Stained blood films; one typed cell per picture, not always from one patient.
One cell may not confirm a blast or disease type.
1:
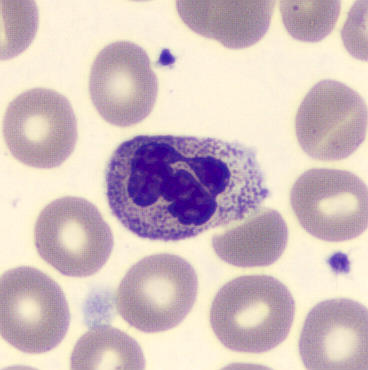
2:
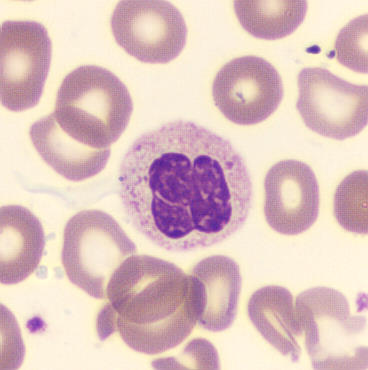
1: neutrophil
2: neutrophil